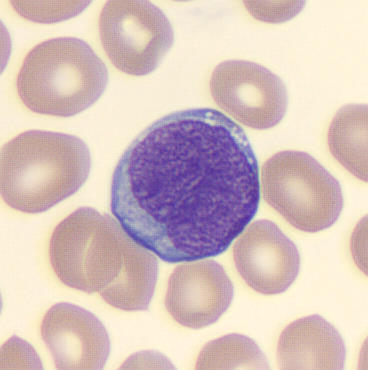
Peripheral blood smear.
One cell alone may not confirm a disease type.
Mantle cell lymphoma cell.